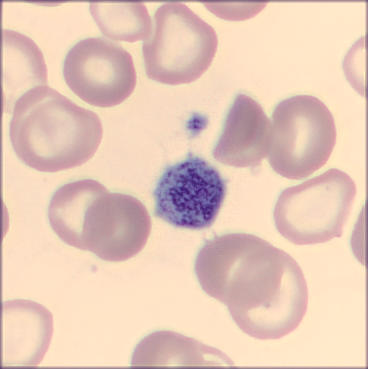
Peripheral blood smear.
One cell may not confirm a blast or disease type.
This is a giant platelet.